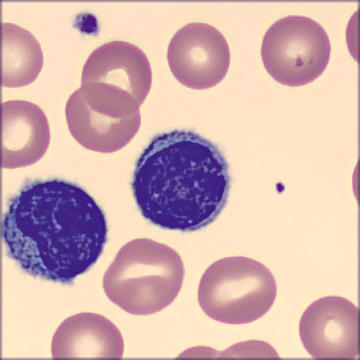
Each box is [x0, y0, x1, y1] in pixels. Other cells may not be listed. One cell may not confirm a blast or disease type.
Blood smear, cell morphology.
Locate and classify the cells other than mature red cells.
Chronic lymphocytic leukemia cell: [0, 178, 104, 273]
Chronic lymphocytic leukemia cell: [131, 125, 232, 233]